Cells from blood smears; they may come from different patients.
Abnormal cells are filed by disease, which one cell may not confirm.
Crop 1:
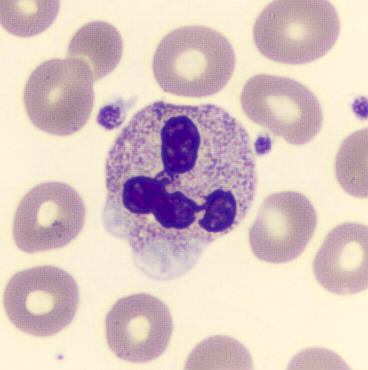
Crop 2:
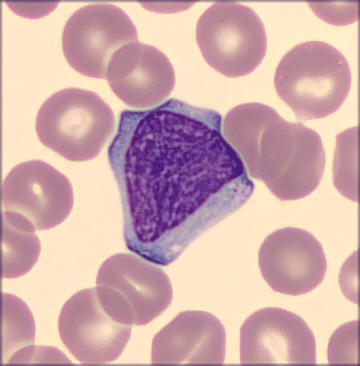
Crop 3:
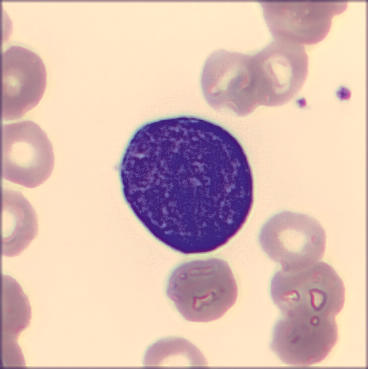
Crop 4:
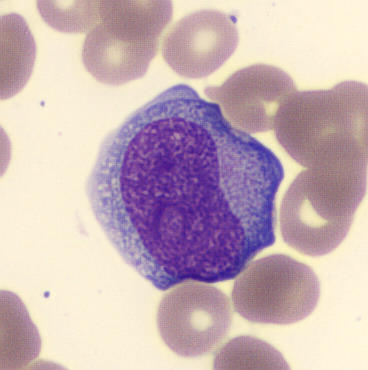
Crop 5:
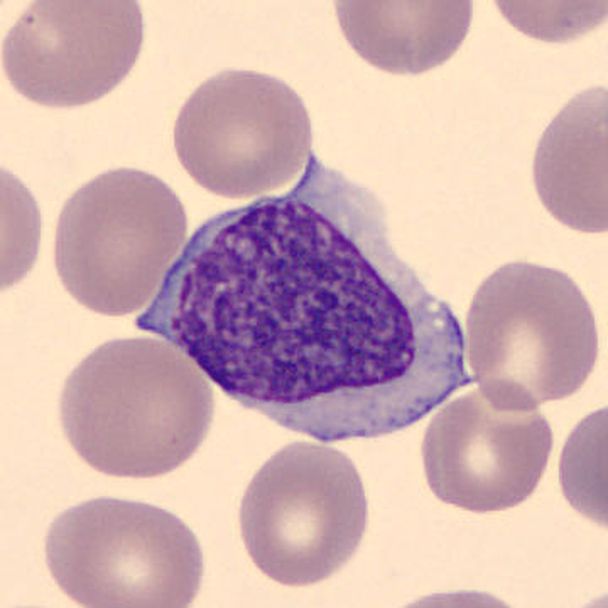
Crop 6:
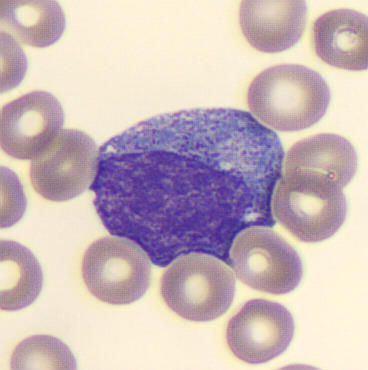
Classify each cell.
Crop 1: neutrophil
Crop 2: hyperbasophilic/activated lymphocyte
Crop 3: lymphoblast
Crop 4: monoblast
Crop 5: hyperbasophilic/activated lymphocyte
Crop 6: promyelocyte